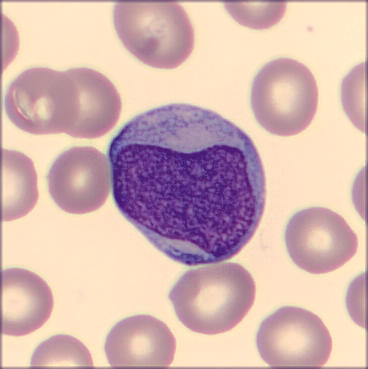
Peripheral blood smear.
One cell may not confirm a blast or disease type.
Classified as a myeloblast.